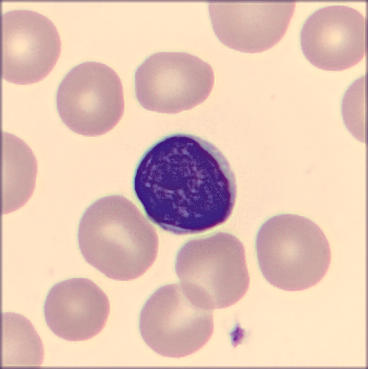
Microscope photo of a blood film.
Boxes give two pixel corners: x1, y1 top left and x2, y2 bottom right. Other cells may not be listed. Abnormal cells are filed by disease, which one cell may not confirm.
Chronic lymphocytic leukemia cell: x1=131 y1=132 x2=237 y2=235